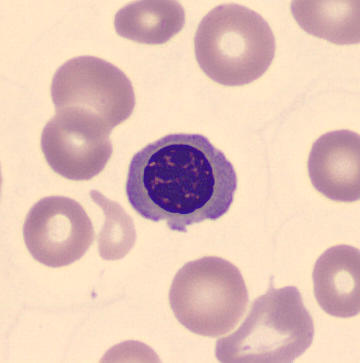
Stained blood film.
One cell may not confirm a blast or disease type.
Classified as an erythroblast.